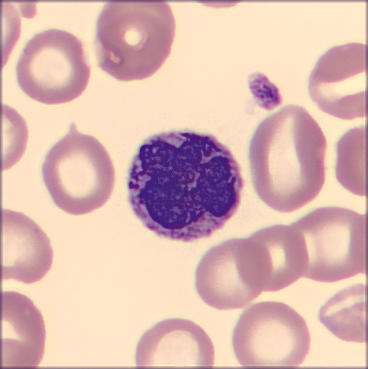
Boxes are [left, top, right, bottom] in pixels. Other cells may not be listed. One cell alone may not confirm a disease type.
Stained blood film.
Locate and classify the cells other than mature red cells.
Basophil: [110, 127, 226, 244]